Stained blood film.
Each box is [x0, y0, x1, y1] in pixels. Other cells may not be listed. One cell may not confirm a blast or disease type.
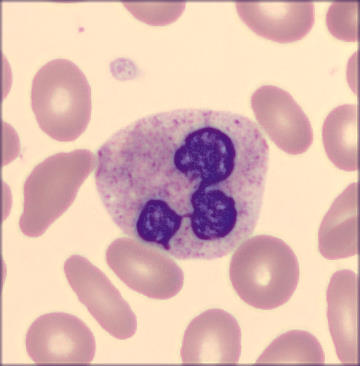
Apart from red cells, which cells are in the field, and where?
Neutrophil: [94, 104, 270, 261]